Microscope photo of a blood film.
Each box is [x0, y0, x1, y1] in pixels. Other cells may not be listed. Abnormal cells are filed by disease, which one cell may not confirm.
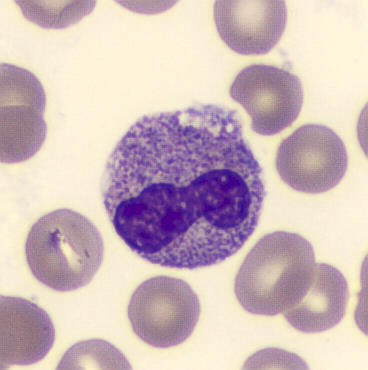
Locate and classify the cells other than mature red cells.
Neutrophil: [98, 101, 269, 272]